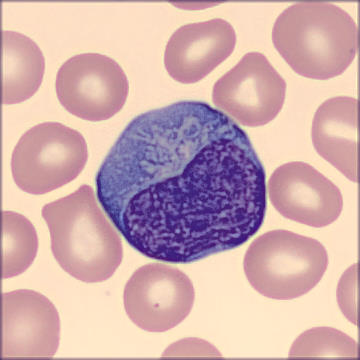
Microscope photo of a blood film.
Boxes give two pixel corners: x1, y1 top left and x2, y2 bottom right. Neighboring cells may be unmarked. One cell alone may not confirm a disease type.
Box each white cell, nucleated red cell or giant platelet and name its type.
Hyperbasophilic/activated lymphocyte: x1=93 y1=98 x2=268 y2=265